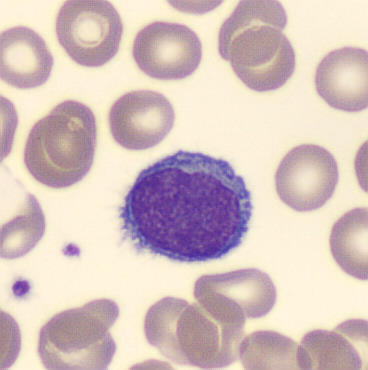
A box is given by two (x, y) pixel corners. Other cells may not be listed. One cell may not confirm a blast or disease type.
Blood smear, cell morphology.
Hyperbasophilic/activated lymphocyte: (116, 145)-(258, 267)